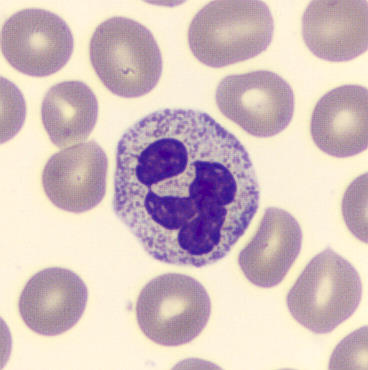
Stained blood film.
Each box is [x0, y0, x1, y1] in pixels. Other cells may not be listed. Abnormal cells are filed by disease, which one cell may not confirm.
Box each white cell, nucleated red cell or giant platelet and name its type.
Neutrophil: [110, 106, 261, 269]